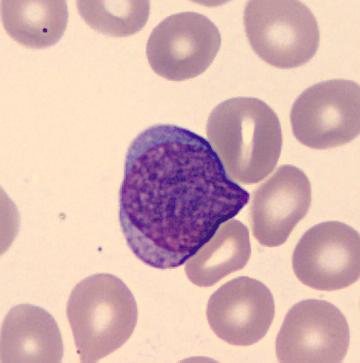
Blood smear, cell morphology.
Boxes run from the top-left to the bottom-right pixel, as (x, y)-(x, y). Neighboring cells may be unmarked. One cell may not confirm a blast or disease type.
Lymphoblast: (115, 121)-(246, 273)